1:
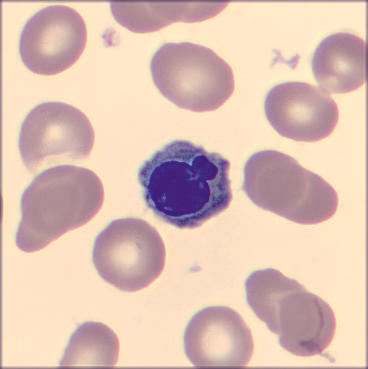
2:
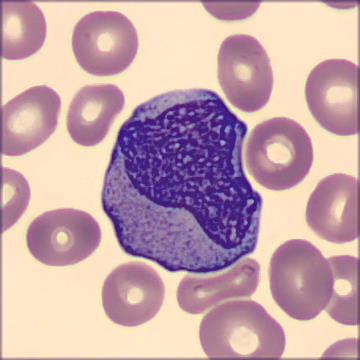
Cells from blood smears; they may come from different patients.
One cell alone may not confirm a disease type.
1: erythroblast
2: acute promyelocytic leukemia (AML-M3) cell